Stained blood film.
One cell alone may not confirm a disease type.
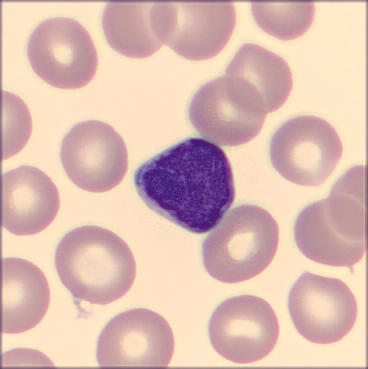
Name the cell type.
Chronic lymphocytic leukemia cell.